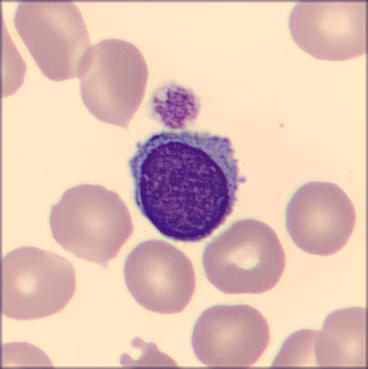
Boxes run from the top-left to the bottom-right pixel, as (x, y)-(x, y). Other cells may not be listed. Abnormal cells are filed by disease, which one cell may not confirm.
Peripheral blood smear.
Lymphocyte: (128, 128)-(239, 241)